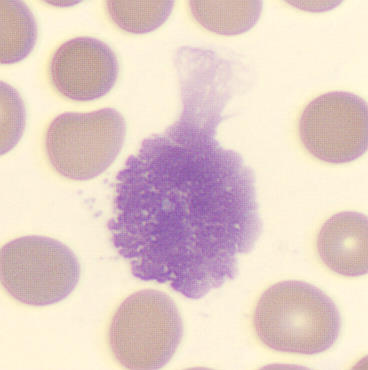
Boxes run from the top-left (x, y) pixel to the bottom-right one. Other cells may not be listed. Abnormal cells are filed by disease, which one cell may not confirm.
Peripheral blood smear.
Lysed cell: (104, 124) to (261, 299)